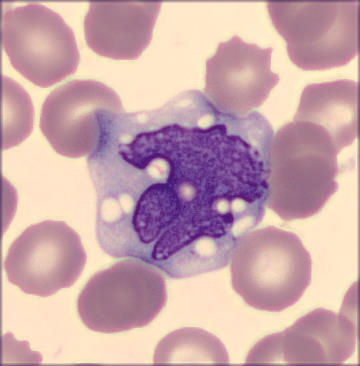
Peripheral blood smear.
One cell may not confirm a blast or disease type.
Classified as a monocyte.